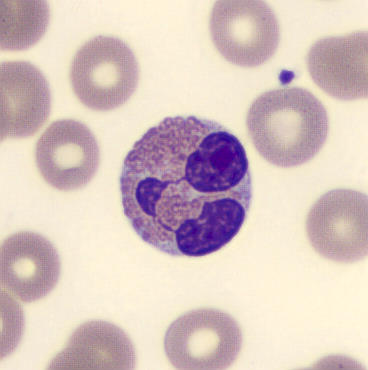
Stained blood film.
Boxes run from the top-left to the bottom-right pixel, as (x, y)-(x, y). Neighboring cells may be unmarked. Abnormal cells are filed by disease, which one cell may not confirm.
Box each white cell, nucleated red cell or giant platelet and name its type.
Eosinophil: (117, 111)-(257, 261)